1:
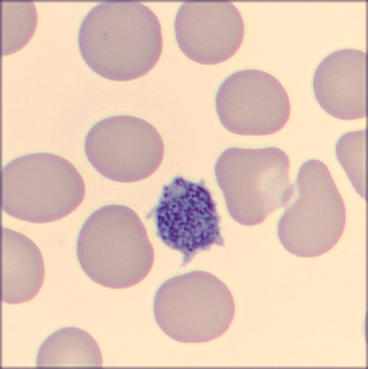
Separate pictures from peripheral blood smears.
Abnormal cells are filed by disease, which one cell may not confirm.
Giant platelet.
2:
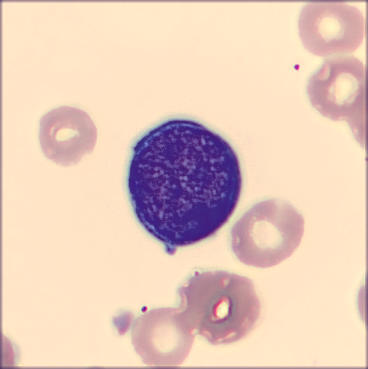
Lymphoblast.
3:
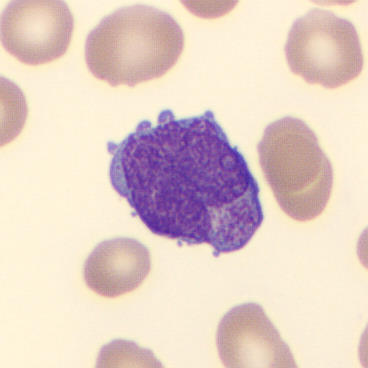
Acute promyelocytic leukemia (AML-M3) cell.
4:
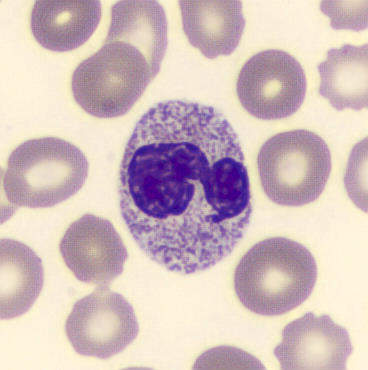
Neutrophil.
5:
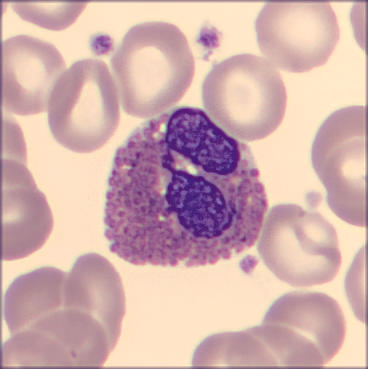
Eosinophil.
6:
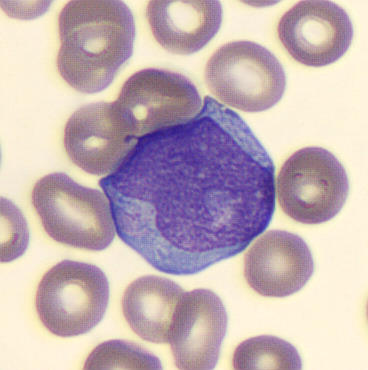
Myeloblast.